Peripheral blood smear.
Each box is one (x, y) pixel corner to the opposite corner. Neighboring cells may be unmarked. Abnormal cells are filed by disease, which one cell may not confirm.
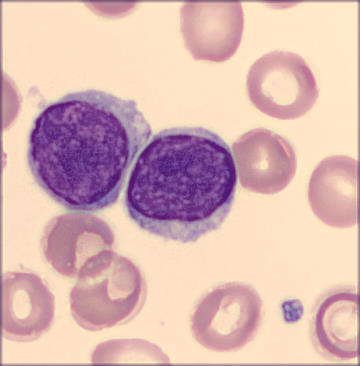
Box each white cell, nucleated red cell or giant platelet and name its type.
Chronic lymphocytic leukemia cell: (24, 87) to (149, 212)
Chronic lymphocytic leukemia cell: (125, 124) to (237, 244)